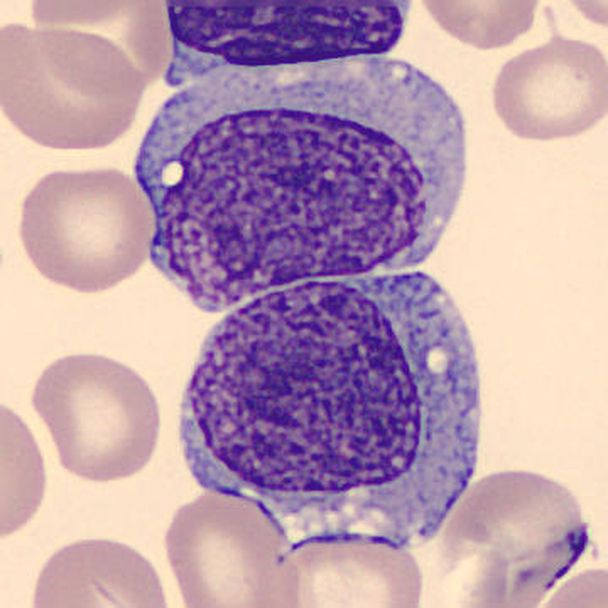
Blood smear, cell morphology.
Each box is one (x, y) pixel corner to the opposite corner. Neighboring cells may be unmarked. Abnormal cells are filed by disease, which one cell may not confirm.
Myeloblast: (136, 37) to (458, 313)
Myeloblast: (179, 268) to (481, 552)